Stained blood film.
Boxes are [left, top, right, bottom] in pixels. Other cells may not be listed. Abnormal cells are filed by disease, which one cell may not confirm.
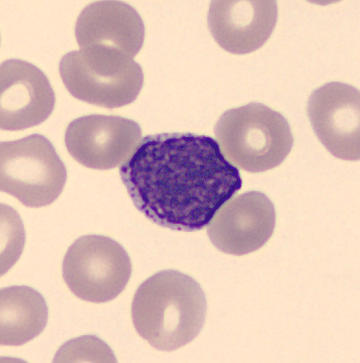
Myelocyte: [120, 129, 239, 233]